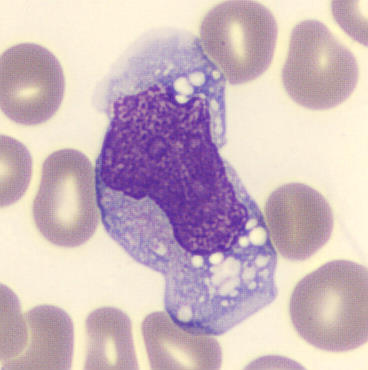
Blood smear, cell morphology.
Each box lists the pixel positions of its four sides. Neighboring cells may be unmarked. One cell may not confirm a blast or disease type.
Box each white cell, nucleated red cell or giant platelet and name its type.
Monocyte: left=91, top=24, right=276, bottom=339